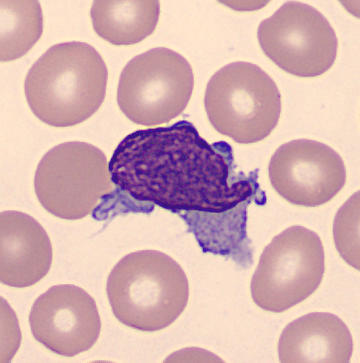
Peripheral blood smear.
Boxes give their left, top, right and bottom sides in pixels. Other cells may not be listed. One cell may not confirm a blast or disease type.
left=105, top=116, right=256, bottom=268: hyperbasophilic/activated lymphocyte